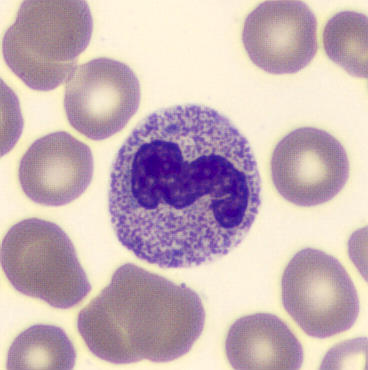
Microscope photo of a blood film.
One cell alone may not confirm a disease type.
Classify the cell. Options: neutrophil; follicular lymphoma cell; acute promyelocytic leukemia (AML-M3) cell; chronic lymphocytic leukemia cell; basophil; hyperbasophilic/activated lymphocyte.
Neutrophil.